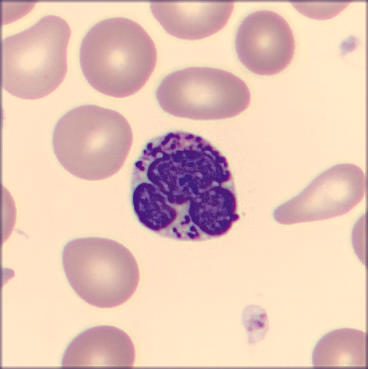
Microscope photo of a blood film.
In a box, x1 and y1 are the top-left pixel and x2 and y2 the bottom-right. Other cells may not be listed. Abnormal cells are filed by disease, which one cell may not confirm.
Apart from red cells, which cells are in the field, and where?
Basophil: x1=129 y1=127 x2=239 y2=244